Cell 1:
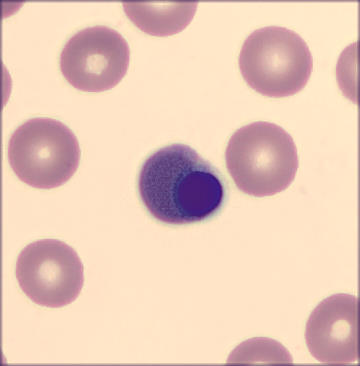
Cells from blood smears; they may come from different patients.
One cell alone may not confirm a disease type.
Erythroblast.
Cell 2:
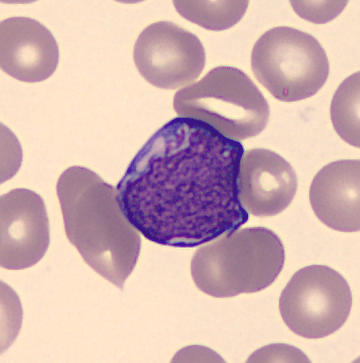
Lymphoblast.